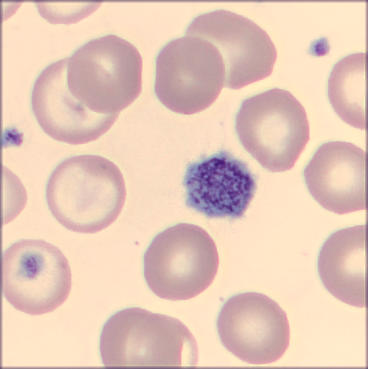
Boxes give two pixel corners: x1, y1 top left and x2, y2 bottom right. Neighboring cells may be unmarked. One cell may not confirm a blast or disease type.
Microscope photo of a blood film.
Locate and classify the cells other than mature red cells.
Giant platelet: x1=179 y1=153 x2=257 y2=219